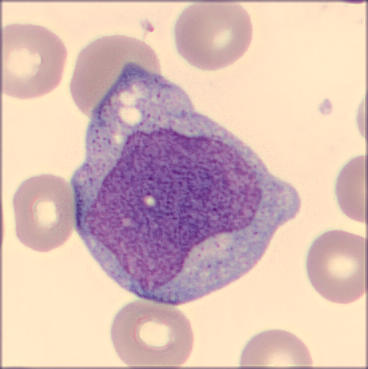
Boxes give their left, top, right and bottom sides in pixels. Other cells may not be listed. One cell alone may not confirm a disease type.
Blood smear, cell morphology.
Monoblast: left=67, top=63, right=295, bottom=307